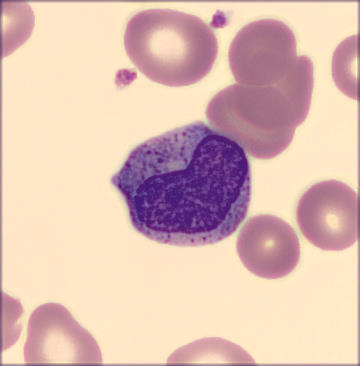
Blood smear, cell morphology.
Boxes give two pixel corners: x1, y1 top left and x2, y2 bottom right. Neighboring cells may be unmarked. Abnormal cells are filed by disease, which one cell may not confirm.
x1=113 y1=120 x2=254 y2=250: metamyelocyte